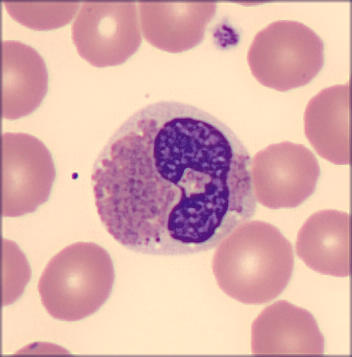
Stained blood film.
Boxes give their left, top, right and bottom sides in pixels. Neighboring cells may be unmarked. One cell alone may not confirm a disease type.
Eosinophil: left=92, top=98, right=253, bottom=259